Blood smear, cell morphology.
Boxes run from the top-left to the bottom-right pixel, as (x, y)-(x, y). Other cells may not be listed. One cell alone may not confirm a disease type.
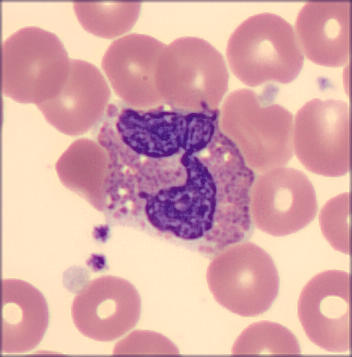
(94, 93)-(255, 258): eosinophil